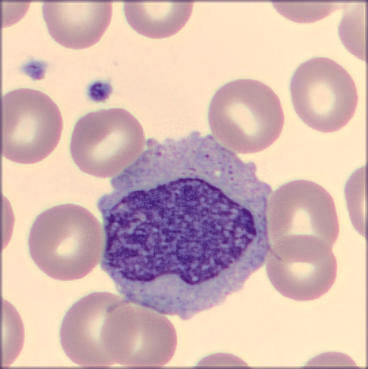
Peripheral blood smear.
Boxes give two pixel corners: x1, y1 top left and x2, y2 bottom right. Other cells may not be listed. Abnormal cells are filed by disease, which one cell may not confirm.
Monocyte: x1=95 y1=132 x2=270 y2=318